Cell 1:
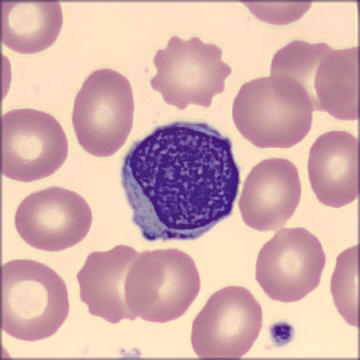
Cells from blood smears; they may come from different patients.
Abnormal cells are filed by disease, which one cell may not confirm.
Lymphocyte.
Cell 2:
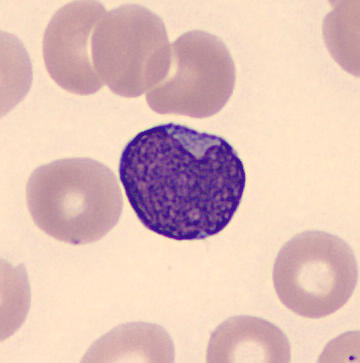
Mantle cell lymphoma cell.
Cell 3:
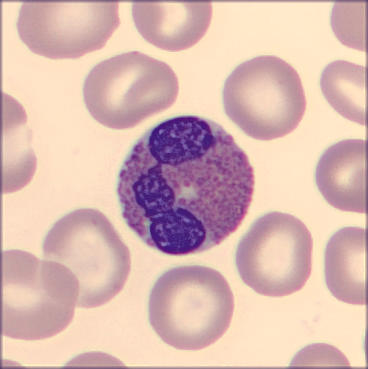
Eosinophil.
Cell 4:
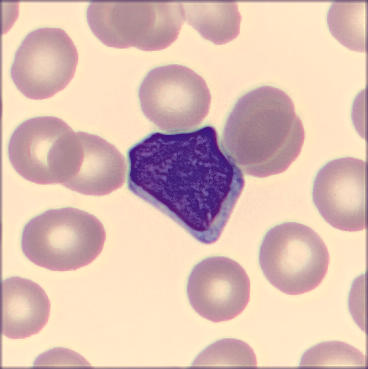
Chronic lymphocytic leukemia cell.